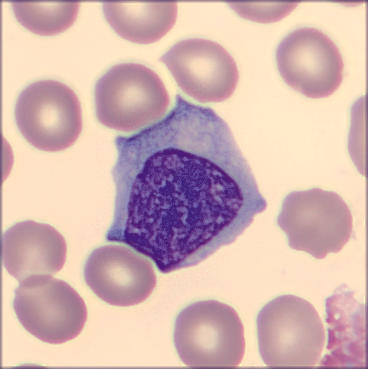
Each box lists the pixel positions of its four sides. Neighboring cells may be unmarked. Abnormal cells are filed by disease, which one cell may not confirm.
Microscope photo of a blood film.
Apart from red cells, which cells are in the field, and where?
Hyperbasophilic/activated lymphocyte: left=105, top=100, right=264, bottom=274